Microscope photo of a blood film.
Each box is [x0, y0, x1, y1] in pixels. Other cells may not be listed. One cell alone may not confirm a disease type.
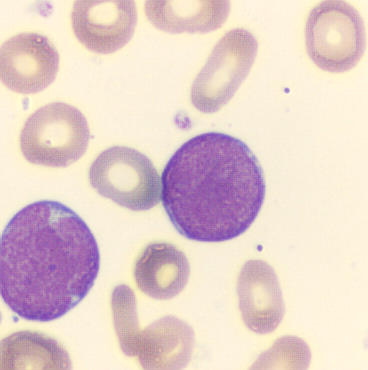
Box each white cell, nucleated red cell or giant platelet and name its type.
Lymphoblast: [1, 196, 102, 325]
Lymphoblast: [158, 128, 268, 245]